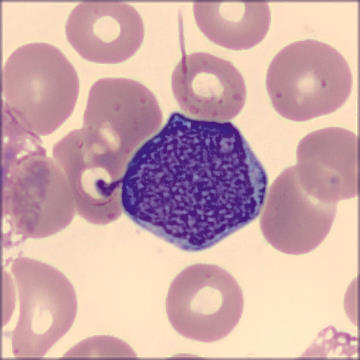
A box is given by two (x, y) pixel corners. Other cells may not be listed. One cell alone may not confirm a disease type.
Blood smear, cell morphology.
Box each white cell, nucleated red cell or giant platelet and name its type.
Undifferentiated blast: (118, 111)-(268, 254)